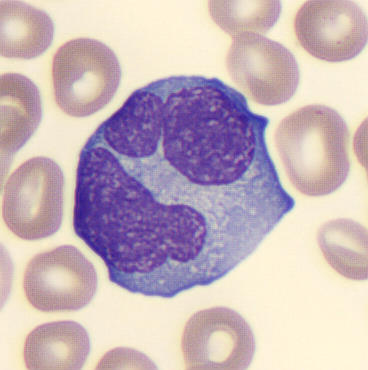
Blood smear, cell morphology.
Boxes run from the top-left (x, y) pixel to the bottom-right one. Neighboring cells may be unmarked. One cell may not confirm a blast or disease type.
Hyperbasophilic/activated lymphocyte: (71, 65) to (294, 300)